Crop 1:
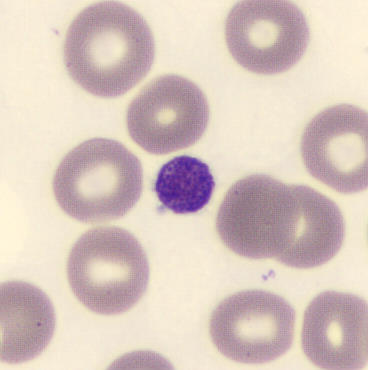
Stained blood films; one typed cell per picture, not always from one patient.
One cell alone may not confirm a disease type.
Giant platelet.
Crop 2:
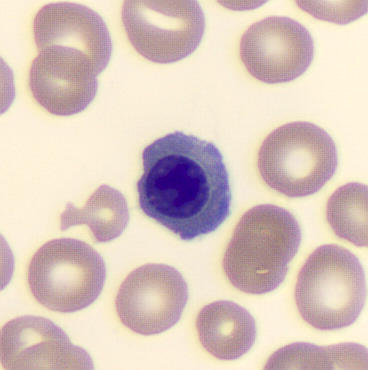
Erythroblast.